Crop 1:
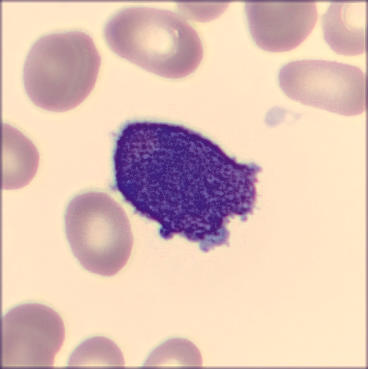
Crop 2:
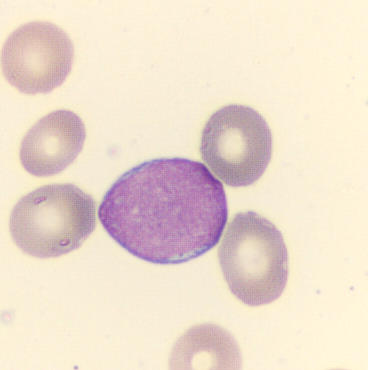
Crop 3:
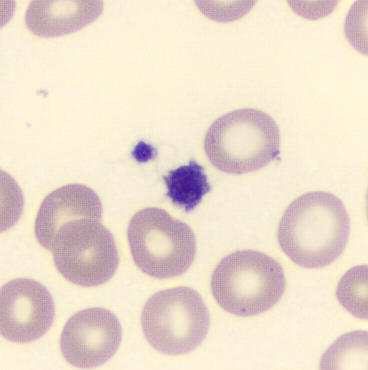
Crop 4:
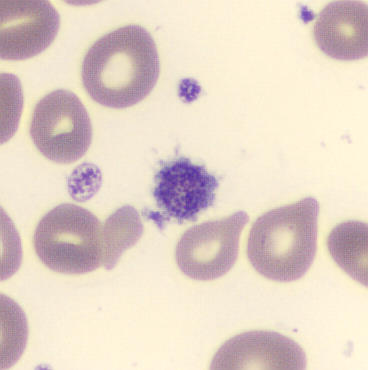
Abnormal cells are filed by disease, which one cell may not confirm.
Cells from blood smears; they may come from different patients.
Crop 1: acute promyelocytic leukemia (AML-M3) cell
Crop 2: lymphoblast
Crop 3: giant platelet
Crop 4: giant platelet